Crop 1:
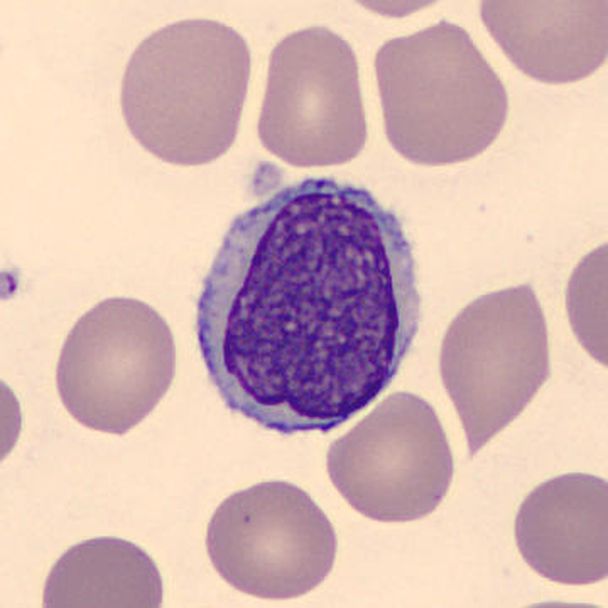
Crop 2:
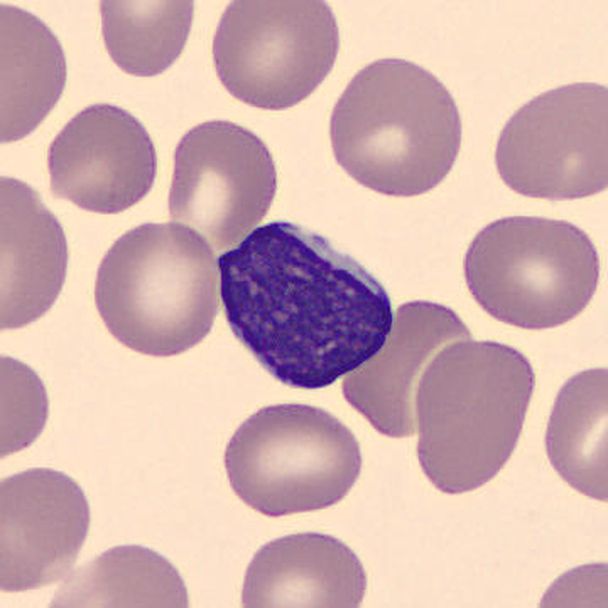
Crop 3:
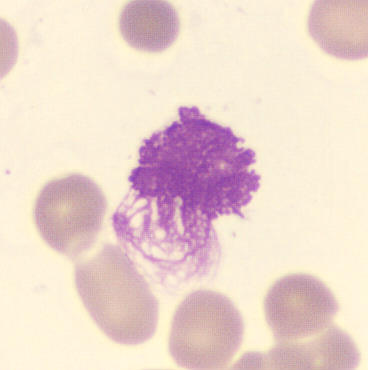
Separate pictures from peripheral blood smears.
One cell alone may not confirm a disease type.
Crop 1: marginal zone lymphoma cell
Crop 2: chronic lymphocytic leukemia cell
Crop 3: lysed cell